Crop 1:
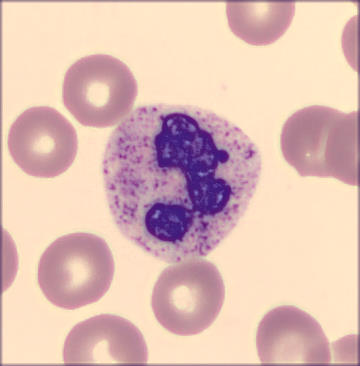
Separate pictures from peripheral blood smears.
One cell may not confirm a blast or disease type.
Neutrophil.
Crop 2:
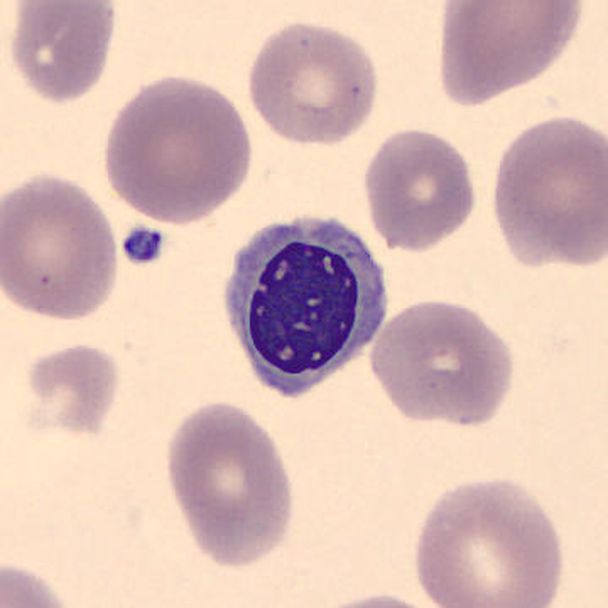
Erythroblast.
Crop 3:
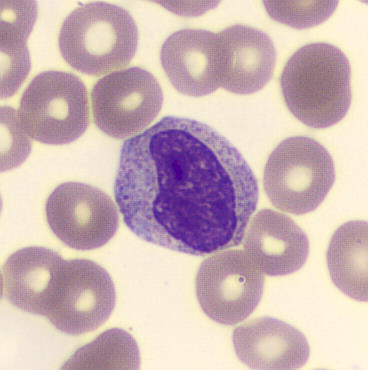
Myelocyte.
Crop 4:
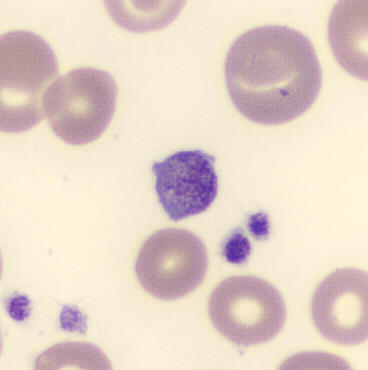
Giant platelet.